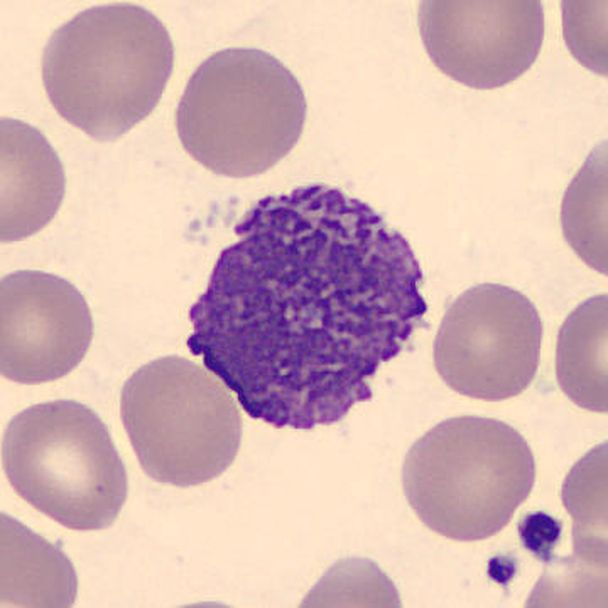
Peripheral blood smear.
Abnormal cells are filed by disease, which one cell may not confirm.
Lysed cell.